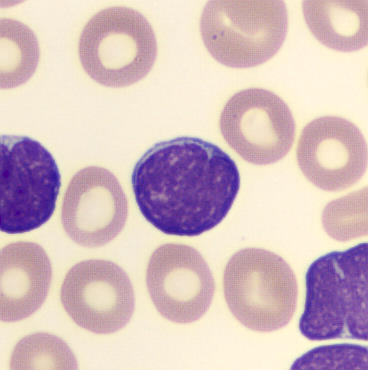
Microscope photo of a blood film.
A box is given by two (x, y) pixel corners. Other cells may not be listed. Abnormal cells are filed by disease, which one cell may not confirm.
Mantle cell lymphoma cell: (129, 133)-(242, 240)